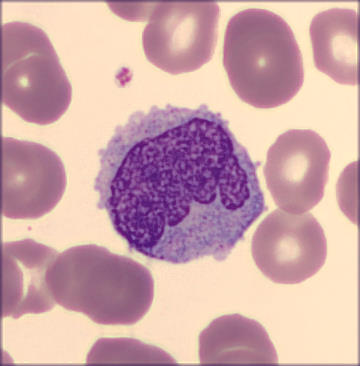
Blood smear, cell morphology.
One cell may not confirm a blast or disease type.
The cell is a monocyte.